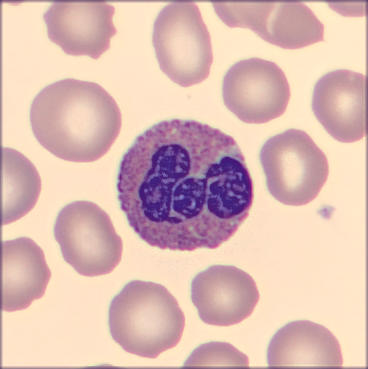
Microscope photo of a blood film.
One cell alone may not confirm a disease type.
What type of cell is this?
This is an eosinophil.